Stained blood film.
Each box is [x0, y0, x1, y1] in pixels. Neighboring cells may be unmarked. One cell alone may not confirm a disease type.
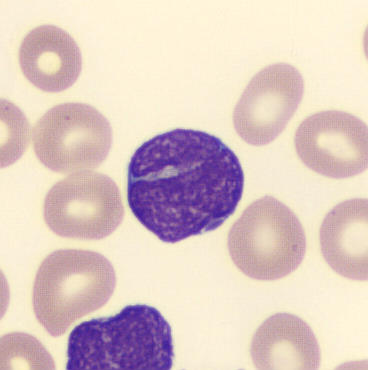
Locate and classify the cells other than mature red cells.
Mantle cell lymphoma cell: [63, 303, 178, 369]
Mantle cell lymphoma cell: [124, 125, 246, 244]